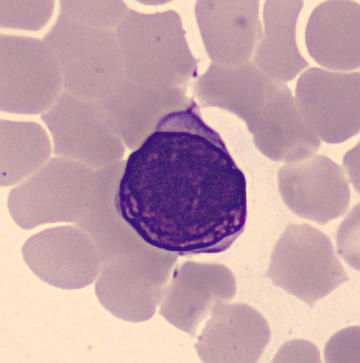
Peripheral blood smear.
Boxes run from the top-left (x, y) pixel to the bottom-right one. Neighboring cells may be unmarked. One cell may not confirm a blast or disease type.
(115, 106) to (250, 257): Sézary cell